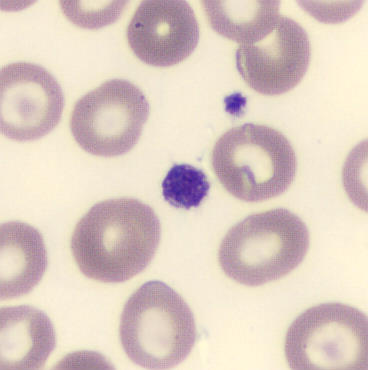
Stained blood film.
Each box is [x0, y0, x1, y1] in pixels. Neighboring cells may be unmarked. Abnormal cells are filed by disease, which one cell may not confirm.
Giant platelet: [146, 154, 219, 207]